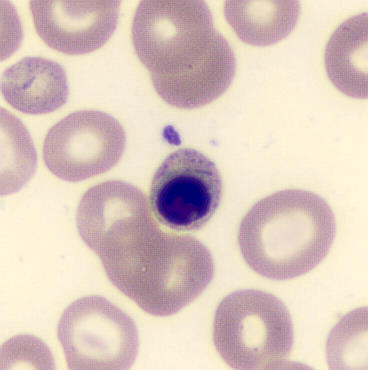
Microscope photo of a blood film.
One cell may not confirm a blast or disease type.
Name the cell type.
The cell is an erythroblast.